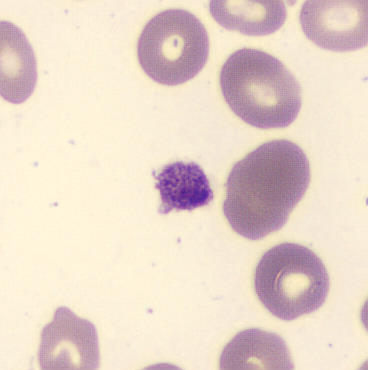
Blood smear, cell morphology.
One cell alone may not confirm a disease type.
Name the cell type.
Giant platelet.